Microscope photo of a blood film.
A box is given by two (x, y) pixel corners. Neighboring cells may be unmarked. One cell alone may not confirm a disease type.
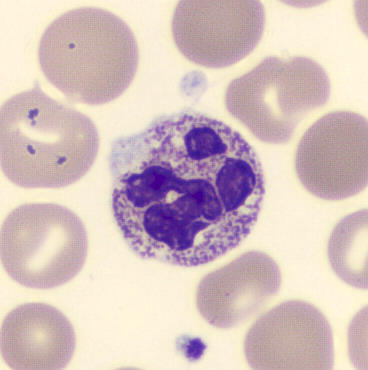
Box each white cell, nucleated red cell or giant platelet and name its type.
Neutrophil: (106, 108)-(268, 269)